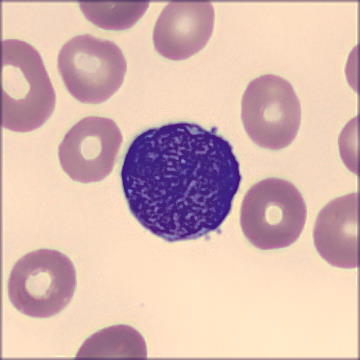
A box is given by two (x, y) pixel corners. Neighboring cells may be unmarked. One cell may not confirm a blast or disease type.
Blood smear, cell morphology.
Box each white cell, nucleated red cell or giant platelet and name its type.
Undifferentiated blast: (119, 119)-(243, 243)